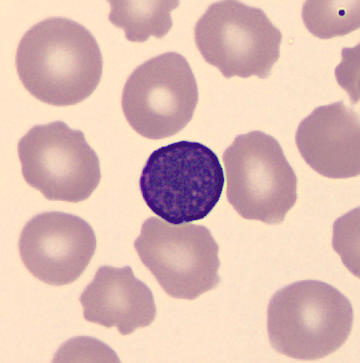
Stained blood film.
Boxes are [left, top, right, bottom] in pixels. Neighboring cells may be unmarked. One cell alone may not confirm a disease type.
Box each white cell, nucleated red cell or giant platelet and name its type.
Follicular lymphoma cell: [136, 139, 225, 223]